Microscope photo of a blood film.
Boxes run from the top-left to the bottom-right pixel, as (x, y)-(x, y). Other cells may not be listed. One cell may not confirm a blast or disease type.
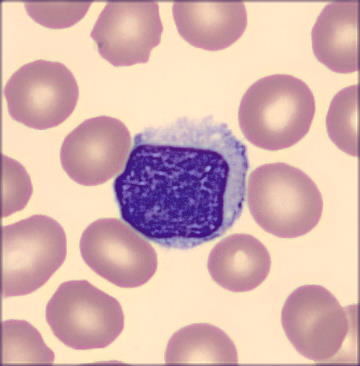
(112, 116)-(249, 251): marginal zone lymphoma cell